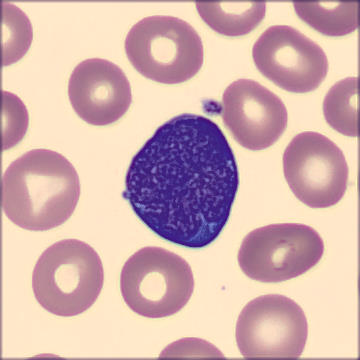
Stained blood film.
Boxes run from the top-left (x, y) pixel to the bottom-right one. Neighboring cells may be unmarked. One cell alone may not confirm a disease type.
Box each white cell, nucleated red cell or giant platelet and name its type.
Acute promyelocytic leukemia (AML-M3) cell: (122, 112) to (242, 250)